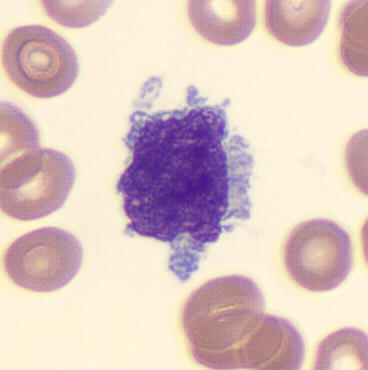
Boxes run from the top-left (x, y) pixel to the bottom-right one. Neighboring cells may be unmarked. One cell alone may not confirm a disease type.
Microscope photo of a blood film.
Undifferentiated blast: (114, 77) to (258, 287)